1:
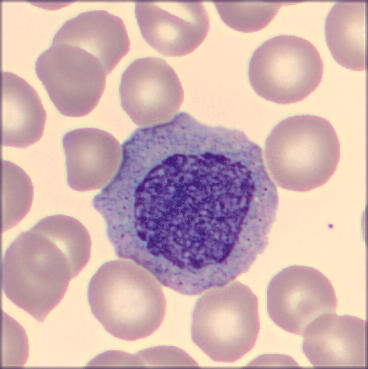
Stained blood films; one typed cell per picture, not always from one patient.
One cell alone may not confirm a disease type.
Monocyte.
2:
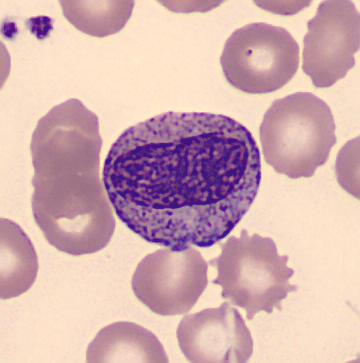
Myelocyte.
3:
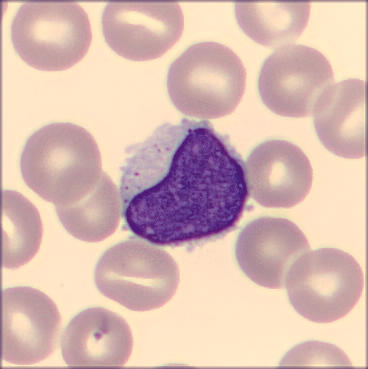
Large granular lymphocyte.